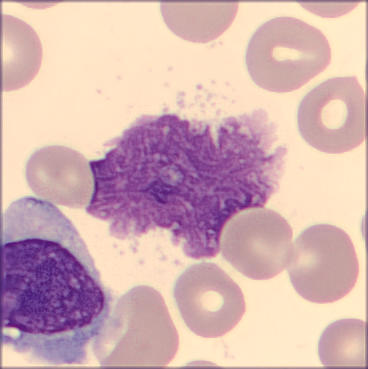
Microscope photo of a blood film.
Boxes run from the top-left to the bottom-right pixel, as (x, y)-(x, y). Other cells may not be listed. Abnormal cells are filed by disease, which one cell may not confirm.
Chronic lymphocytic leukemia cell: (0, 198)-(104, 362)
Lysed cell: (84, 111)-(282, 260)